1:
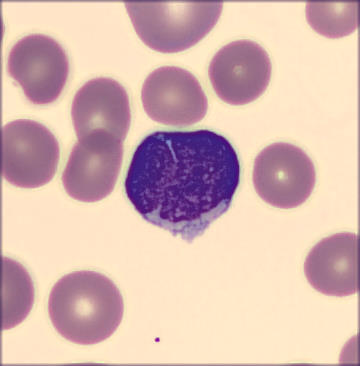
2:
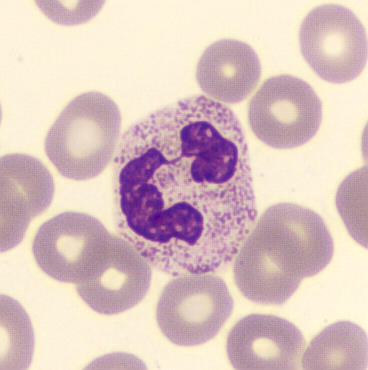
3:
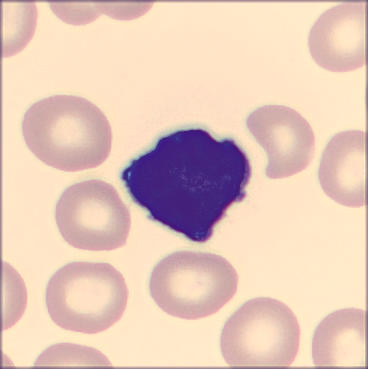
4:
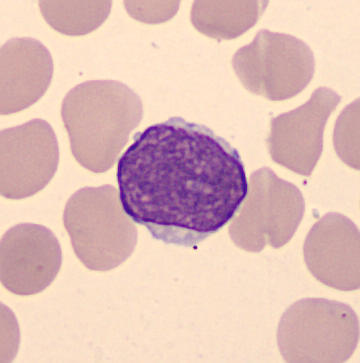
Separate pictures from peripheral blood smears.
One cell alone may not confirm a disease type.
1: follicular lymphoma cell
2: neutrophil
3: Sézary cell
4: mantle cell lymphoma cell